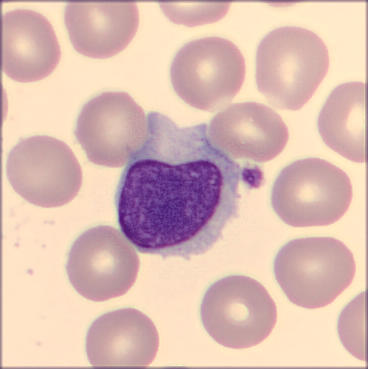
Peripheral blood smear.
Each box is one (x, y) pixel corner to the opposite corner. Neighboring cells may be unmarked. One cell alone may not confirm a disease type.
Chronic lymphocytic leukemia cell: (112, 115) to (240, 260)